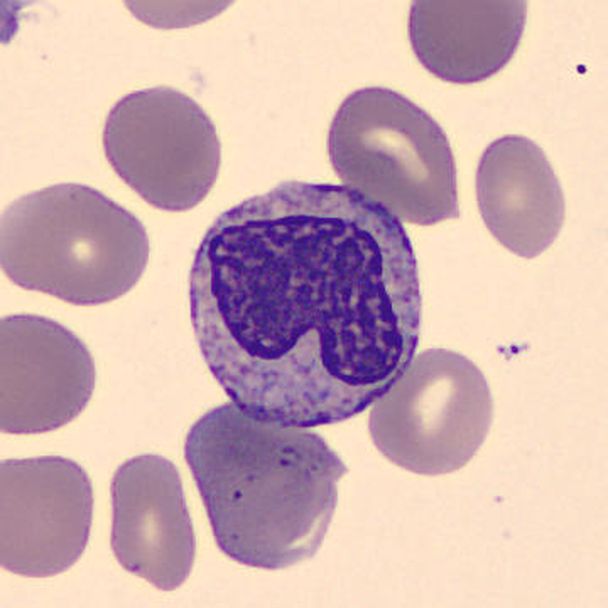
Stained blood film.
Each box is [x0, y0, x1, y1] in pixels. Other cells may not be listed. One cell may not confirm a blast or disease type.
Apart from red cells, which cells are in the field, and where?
Metamyelocyte: [186, 175, 424, 427]